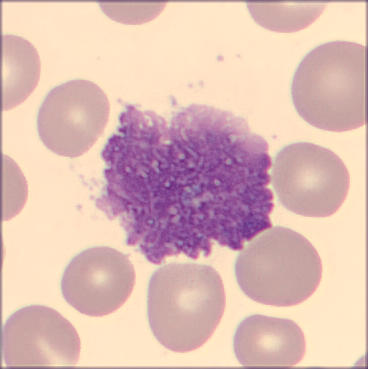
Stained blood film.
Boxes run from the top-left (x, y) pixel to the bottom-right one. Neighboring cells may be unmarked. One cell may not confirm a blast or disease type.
(96, 103) to (275, 265): lysed cell